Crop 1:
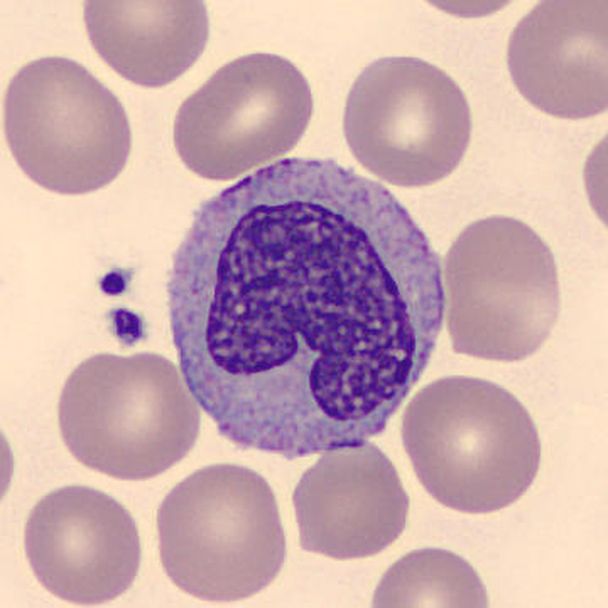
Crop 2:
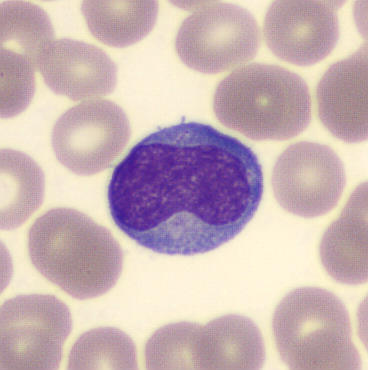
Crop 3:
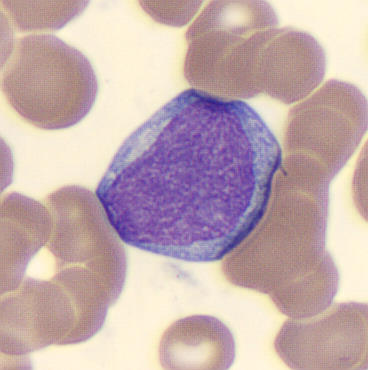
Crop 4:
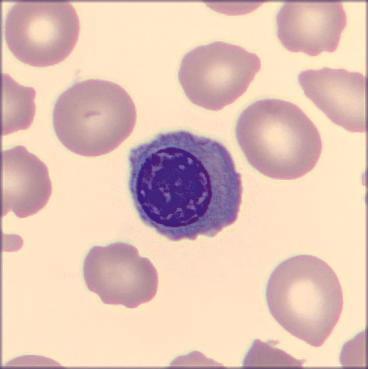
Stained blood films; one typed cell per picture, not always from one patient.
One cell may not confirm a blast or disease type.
Crop 1: monocyte
Crop 2: hyperbasophilic/activated lymphocyte
Crop 3: monoblast
Crop 4: erythroblast